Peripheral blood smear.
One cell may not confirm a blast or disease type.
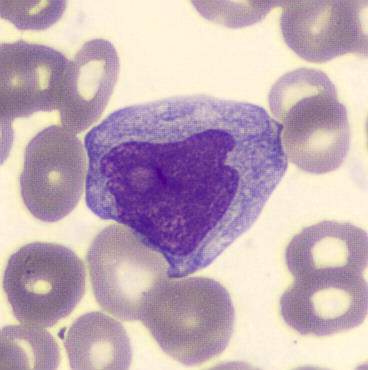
Classified as a monoblast.